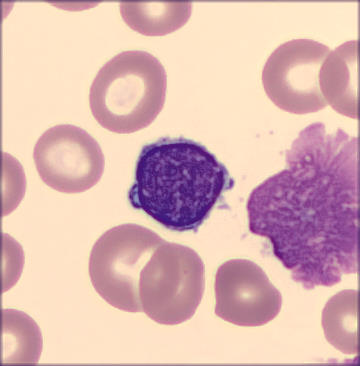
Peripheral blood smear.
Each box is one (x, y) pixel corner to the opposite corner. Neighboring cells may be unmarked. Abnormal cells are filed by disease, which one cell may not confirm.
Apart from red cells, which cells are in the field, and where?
Chronic lymphocytic leukemia cell: (128, 134) to (228, 232)
Lysed cell: (258, 128) to (360, 258)